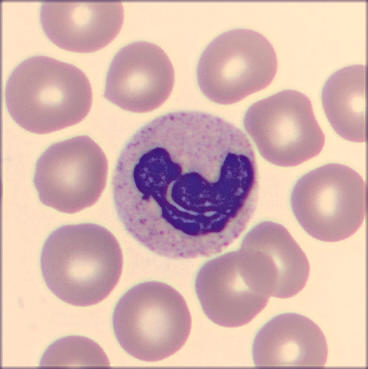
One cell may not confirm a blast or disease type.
Microscope photo of a blood film.
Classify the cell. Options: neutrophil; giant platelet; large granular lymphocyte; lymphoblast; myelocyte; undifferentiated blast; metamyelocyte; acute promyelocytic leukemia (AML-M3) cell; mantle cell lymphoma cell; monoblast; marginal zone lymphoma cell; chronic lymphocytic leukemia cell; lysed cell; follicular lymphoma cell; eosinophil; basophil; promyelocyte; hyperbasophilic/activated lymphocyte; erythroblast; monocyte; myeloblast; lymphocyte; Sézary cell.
Neutrophil.